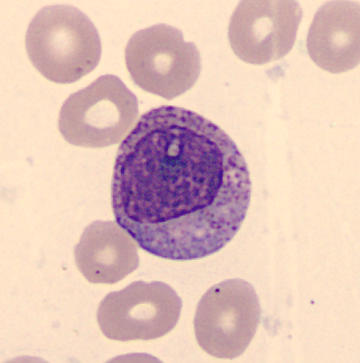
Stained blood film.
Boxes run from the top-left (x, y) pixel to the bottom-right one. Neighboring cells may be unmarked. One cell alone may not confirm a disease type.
(109, 104) to (254, 263): myelocyte